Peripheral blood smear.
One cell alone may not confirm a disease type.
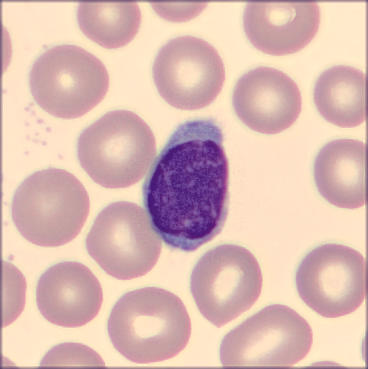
Chronic lymphocytic leukemia cell.